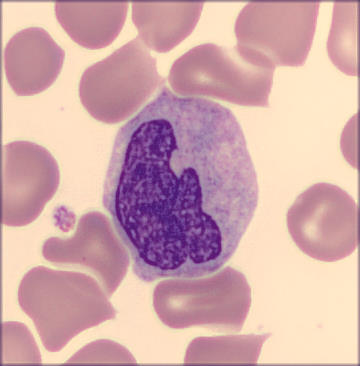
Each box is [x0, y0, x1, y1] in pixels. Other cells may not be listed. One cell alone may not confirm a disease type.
Blood smear, cell morphology.
Monocyte: [100, 90, 259, 281]